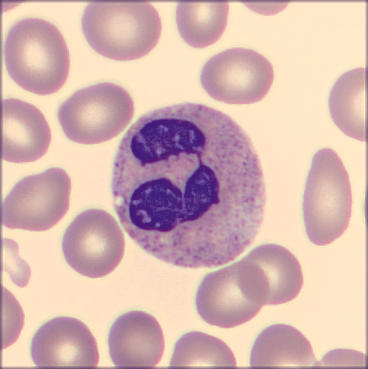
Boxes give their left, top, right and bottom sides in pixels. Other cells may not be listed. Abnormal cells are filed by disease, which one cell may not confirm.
Stained blood film.
left=108, top=102, right=266, bottom=271: neutrophil